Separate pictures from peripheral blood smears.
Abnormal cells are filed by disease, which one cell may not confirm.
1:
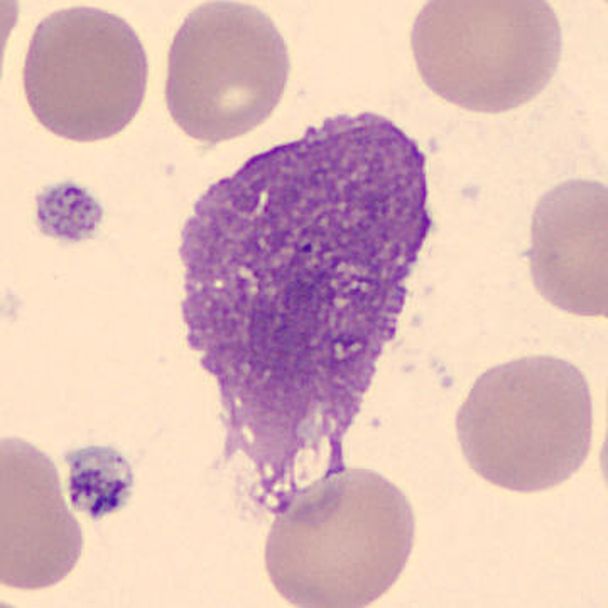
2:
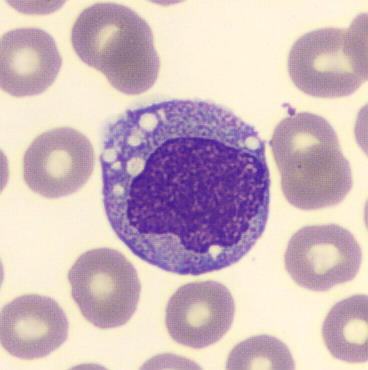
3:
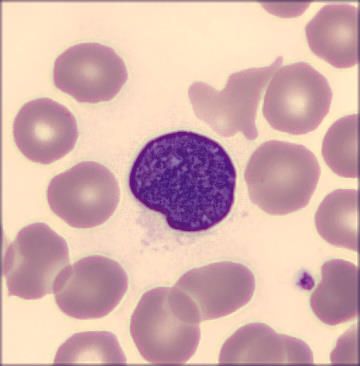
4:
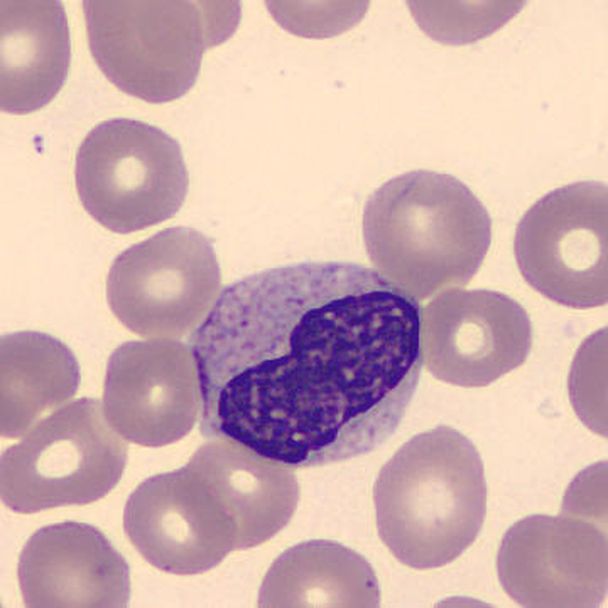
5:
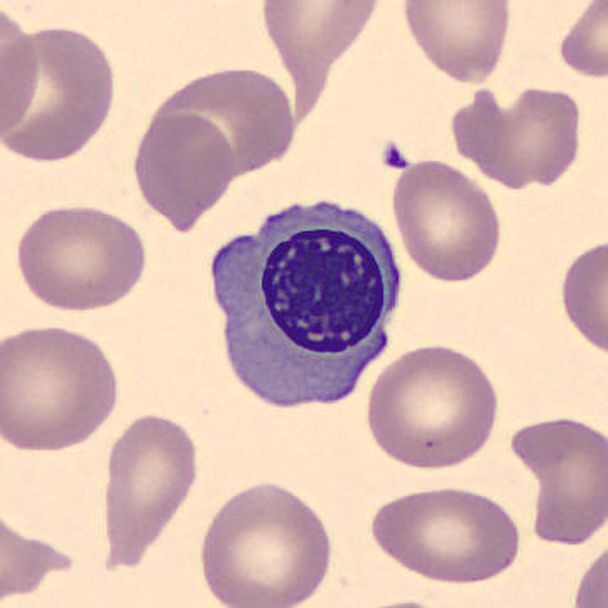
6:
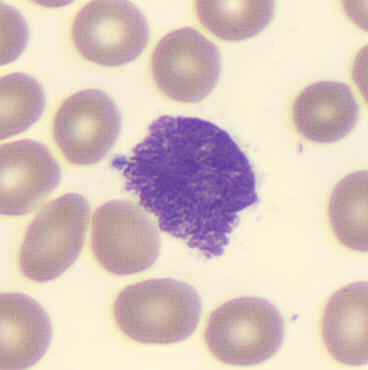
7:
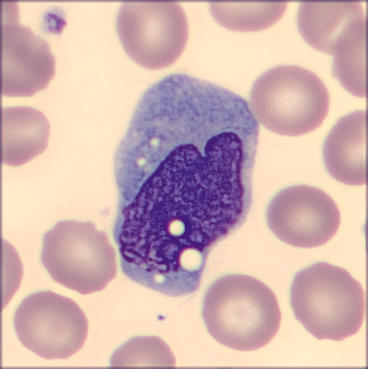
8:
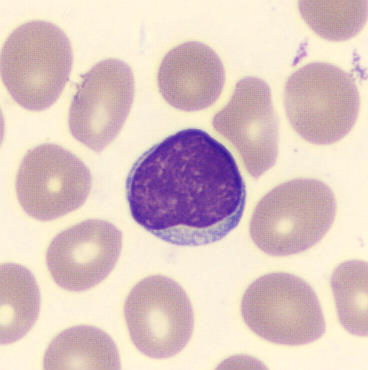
1: lysed cell
2: monocyte
3: lysed cell
4: metamyelocyte
5: erythroblast
6: lysed cell
7: hyperbasophilic/activated lymphocyte
8: chronic lymphocytic leukemia cell